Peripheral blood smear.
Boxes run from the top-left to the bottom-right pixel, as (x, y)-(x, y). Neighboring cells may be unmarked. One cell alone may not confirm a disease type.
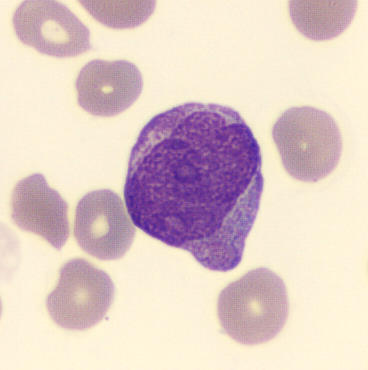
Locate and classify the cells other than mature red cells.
Acute promyelocytic leukemia (AML-M3) cell: (120, 99)-(267, 272)